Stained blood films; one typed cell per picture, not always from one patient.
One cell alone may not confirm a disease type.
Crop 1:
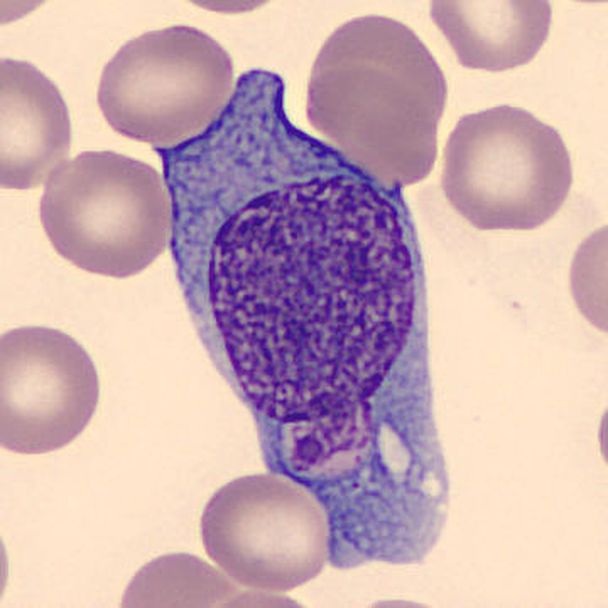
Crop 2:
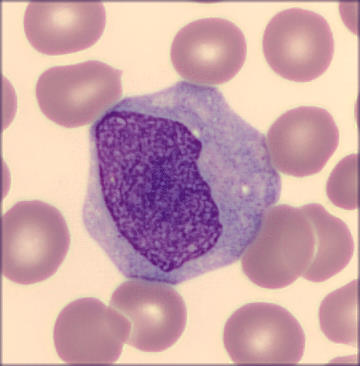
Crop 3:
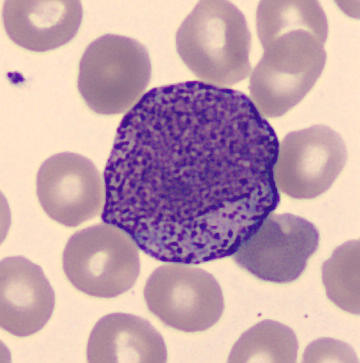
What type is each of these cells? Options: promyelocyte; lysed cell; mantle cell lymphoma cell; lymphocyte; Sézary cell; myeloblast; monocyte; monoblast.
Crop 1: monoblast
Crop 2: monocyte
Crop 3: promyelocyte